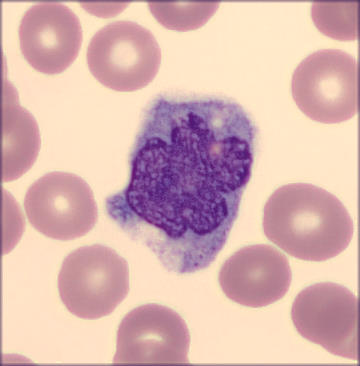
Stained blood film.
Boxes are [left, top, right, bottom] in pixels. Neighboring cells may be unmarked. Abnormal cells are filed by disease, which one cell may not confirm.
Monocyte: [107, 87, 258, 276]